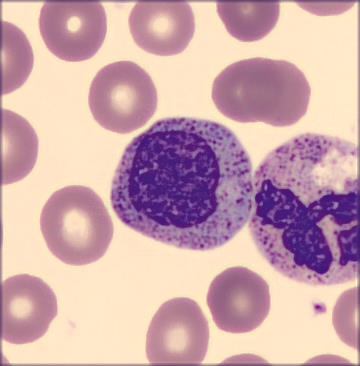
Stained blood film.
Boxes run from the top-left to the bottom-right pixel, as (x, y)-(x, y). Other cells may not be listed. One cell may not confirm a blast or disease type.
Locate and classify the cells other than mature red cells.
Myelocyte: (108, 115)-(255, 254)
Neutrophil: (269, 116)-(360, 286)